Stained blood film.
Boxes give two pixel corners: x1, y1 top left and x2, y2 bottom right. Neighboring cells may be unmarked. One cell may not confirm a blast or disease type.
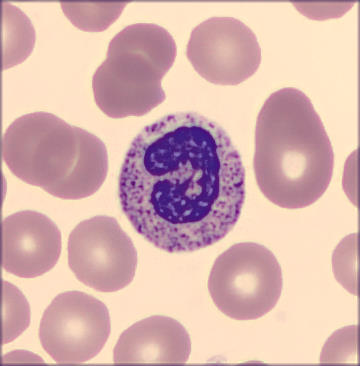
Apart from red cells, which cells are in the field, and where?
Neutrophil: x1=117 y1=107 x2=247 y2=255